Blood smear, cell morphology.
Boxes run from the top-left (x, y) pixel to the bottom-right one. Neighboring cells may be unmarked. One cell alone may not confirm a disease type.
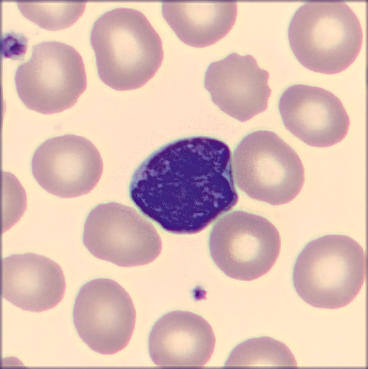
Chronic lymphocytic leukemia cell: (127, 133) to (239, 235)